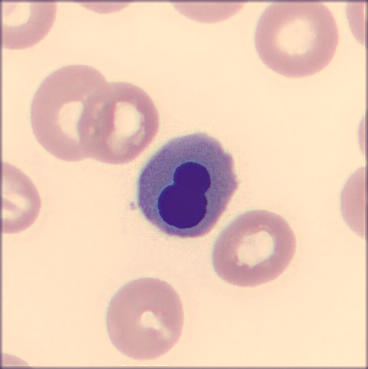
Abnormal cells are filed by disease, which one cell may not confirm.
Peripheral blood smear.
Classified as an erythroblast.